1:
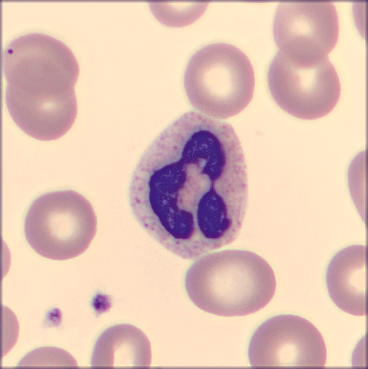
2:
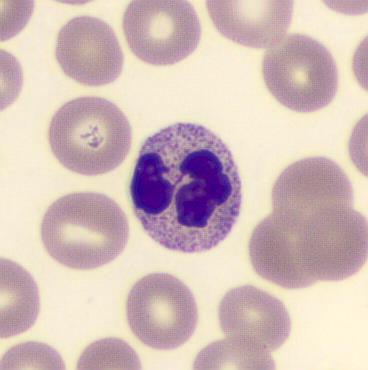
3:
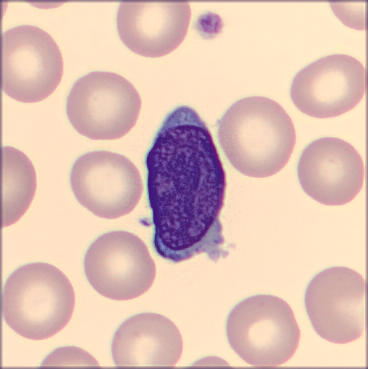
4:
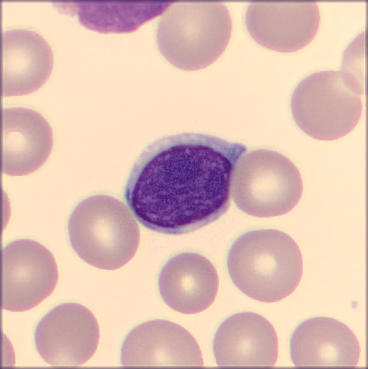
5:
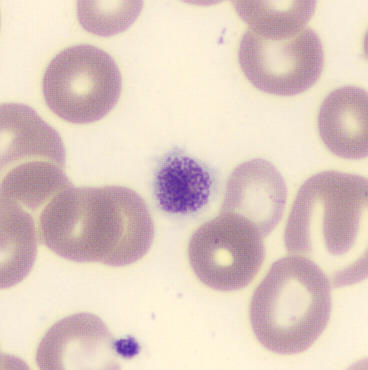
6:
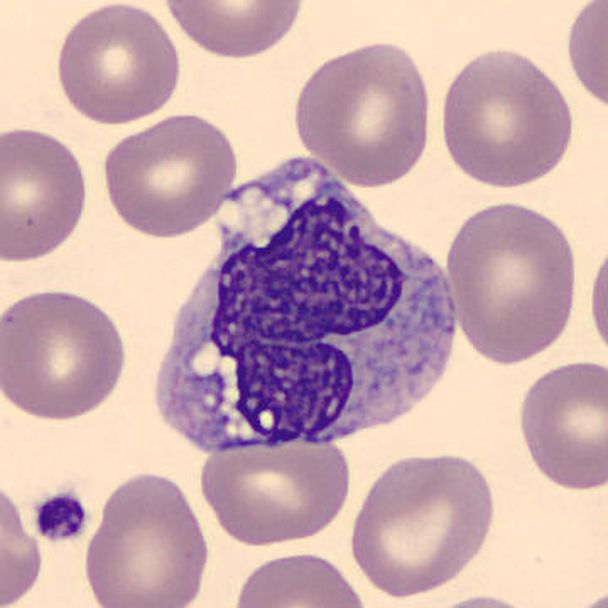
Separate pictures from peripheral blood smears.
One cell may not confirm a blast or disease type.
1: neutrophil
2: neutrophil
3: Sézary cell
4: chronic lymphocytic leukemia cell
5: giant platelet
6: monocyte